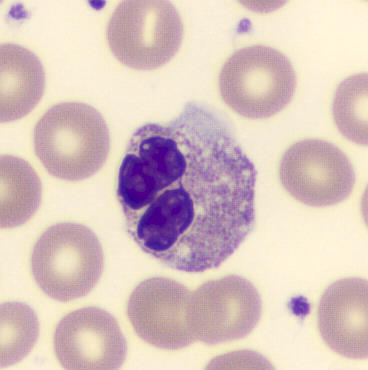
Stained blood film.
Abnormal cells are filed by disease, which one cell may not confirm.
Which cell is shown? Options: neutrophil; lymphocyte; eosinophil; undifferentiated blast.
Neutrophil.